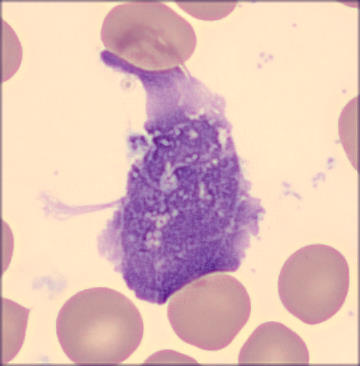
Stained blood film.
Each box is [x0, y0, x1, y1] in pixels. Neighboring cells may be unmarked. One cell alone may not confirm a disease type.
Lysed cell: [98, 61, 265, 308]